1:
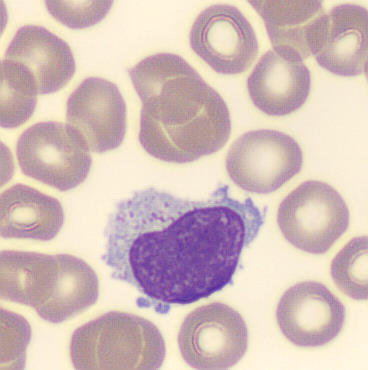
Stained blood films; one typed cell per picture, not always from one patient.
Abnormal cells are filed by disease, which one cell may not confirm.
Large granular lymphocyte.
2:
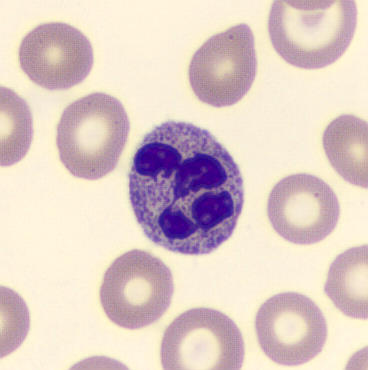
Neutrophil.
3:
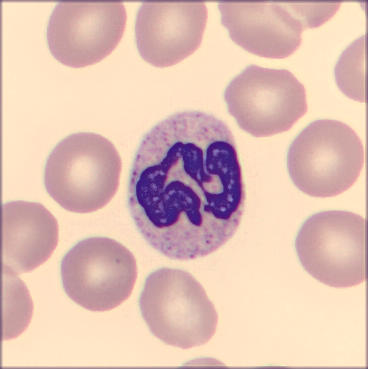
Neutrophil.